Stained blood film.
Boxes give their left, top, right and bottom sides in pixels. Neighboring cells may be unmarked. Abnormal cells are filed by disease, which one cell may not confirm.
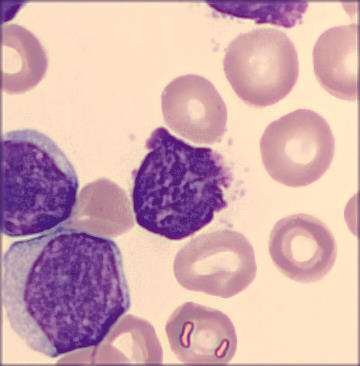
Chronic lymphocytic leukemia cell: left=0, top=1, right=37, bottom=25
Chronic lymphocytic leukemia cell: left=0, top=126, right=78, bottom=239
Chronic lymphocytic leukemia cell: left=2, top=223, right=130, bottom=360
3 cells are marked: chronic lymphocytic leukemia cell (3).